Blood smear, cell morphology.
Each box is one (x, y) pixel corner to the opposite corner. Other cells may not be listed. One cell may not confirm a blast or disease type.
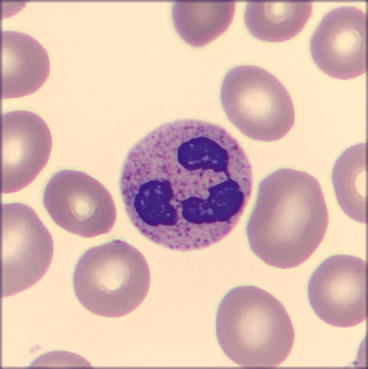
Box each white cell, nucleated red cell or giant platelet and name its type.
Neutrophil: (118, 116) to (255, 253)